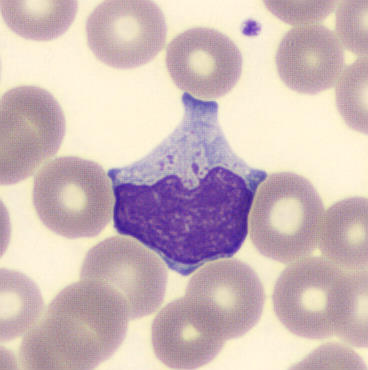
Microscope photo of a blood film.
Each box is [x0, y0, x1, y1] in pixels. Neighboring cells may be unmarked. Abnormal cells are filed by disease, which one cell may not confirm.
[106, 98, 268, 278]: large granular lymphocyte